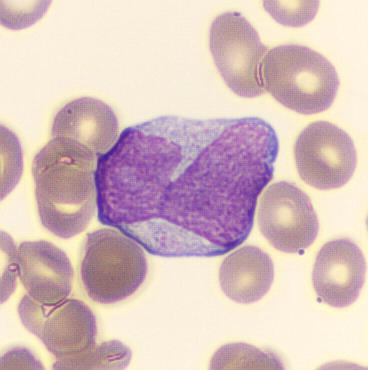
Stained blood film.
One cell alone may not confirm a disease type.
Cell type: acute promyelocytic leukemia (AML-M3) cell.